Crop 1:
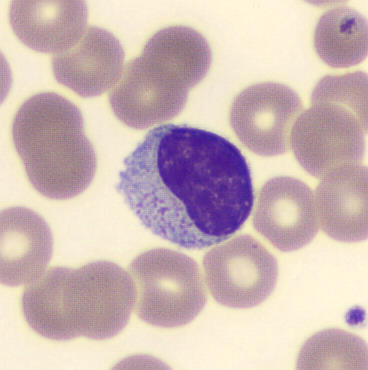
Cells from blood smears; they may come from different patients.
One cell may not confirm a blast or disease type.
Large granular lymphocyte.
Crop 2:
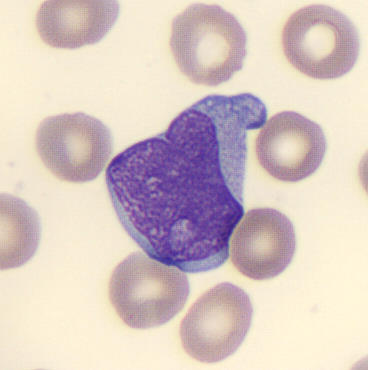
Myeloblast.